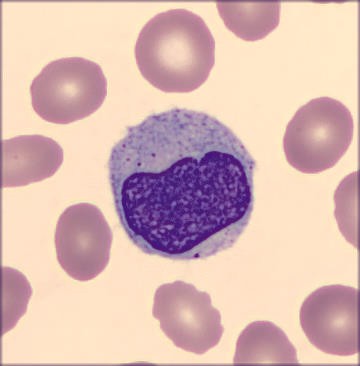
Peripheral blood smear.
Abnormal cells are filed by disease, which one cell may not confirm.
This is a monocyte.